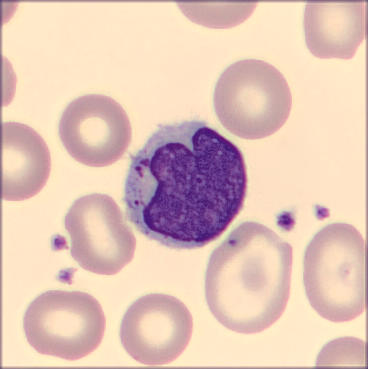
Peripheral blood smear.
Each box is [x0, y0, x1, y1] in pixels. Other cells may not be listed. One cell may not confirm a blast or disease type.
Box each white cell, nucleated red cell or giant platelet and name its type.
Large granular lymphocyte: [122, 118, 248, 249]